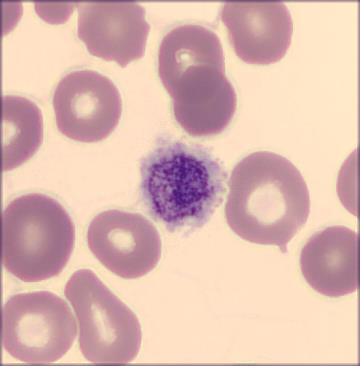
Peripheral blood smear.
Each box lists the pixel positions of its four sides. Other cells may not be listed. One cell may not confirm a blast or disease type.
Giant platelet: left=137, top=140, right=226, bottom=234